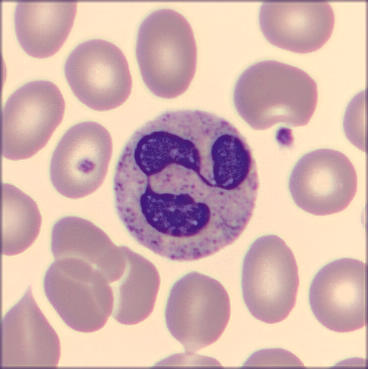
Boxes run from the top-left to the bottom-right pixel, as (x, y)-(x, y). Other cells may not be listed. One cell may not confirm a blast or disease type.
Stained blood film.
(112, 106)-(259, 260): neutrophil